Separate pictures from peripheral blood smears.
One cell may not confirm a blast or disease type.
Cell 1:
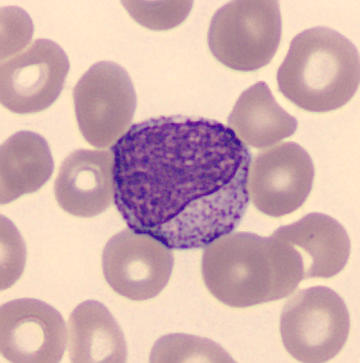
Myelocyte.
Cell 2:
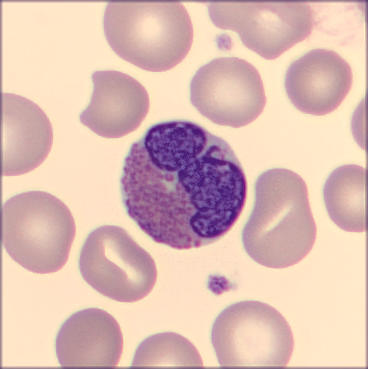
Eosinophil.
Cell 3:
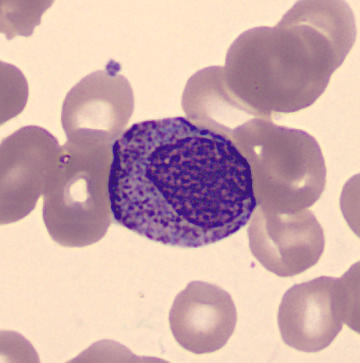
Myelocyte.
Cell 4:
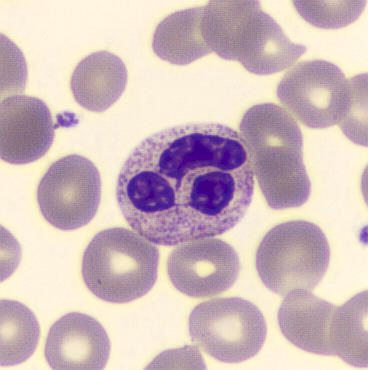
Neutrophil.